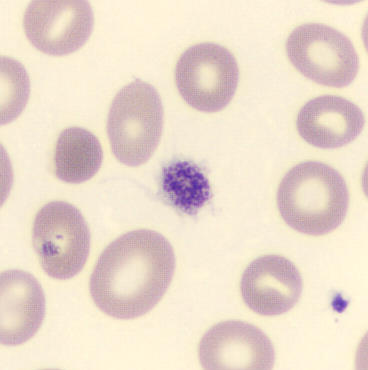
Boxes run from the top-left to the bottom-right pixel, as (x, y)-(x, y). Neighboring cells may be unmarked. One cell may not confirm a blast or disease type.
Microscope photo of a blood film.
Giant platelet: (149, 140)-(217, 217)